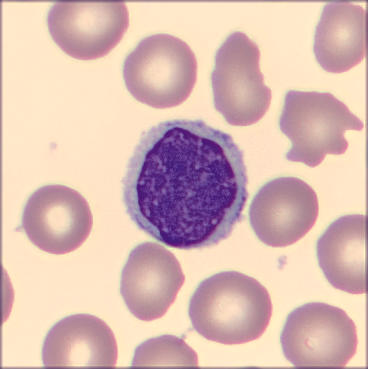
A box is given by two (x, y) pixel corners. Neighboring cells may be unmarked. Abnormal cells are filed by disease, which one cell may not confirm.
Peripheral blood smear.
Lymphocyte: (121, 117)-(249, 250)